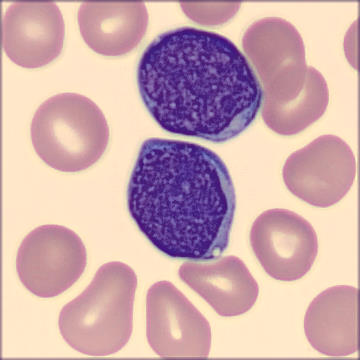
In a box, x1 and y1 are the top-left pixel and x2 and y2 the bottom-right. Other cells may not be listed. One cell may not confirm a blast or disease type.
Stained blood film.
Undifferentiated blast: x1=125 y1=137 x2=239 y2=262
Undifferentiated blast: x1=136 y1=25 x2=261 y2=142